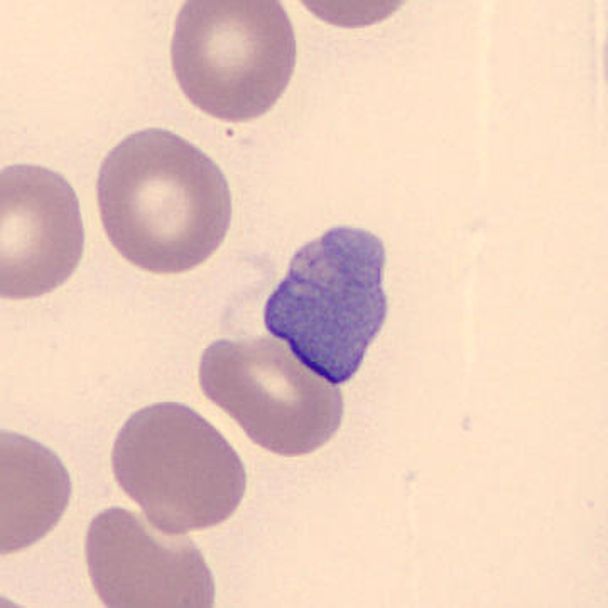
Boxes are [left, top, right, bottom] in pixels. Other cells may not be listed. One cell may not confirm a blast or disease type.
Blood smear, cell morphology.
[246, 216, 378, 384]: lysed cell